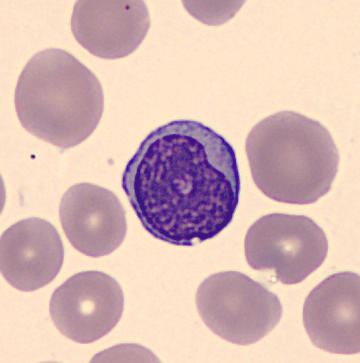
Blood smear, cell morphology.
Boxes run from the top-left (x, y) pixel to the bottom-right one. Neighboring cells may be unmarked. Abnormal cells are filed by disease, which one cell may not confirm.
(121, 118) to (242, 246): chronic lymphocytic leukemia cell